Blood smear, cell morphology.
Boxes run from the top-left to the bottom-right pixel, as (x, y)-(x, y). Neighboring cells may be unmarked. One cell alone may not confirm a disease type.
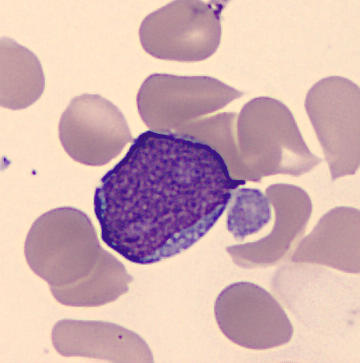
(93, 126)-(233, 264): myeloblast